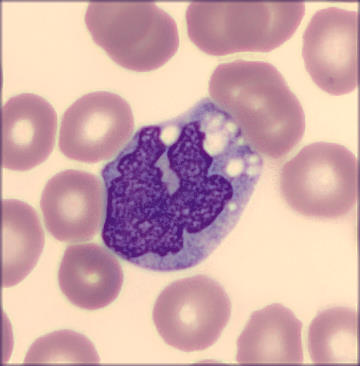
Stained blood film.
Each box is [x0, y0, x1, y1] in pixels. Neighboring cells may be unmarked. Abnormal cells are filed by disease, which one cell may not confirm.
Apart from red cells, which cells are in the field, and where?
Monocyte: [95, 99, 263, 275]